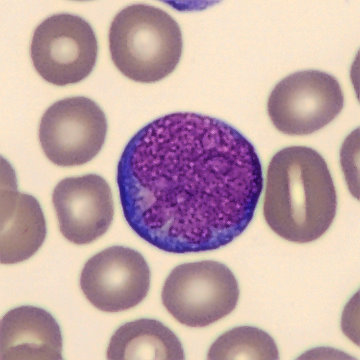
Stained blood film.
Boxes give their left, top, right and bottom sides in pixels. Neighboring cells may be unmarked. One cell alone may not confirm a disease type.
left=111, top=108, right=266, bottom=256: undifferentiated blast